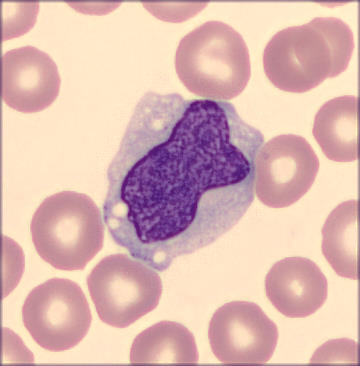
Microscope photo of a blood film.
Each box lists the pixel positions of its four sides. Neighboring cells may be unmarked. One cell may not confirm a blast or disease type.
Monocyte: left=100, top=89, right=264, bottom=270